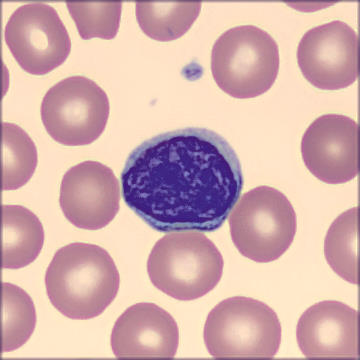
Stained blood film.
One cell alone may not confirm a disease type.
The cell is a chronic lymphocytic leukemia cell.